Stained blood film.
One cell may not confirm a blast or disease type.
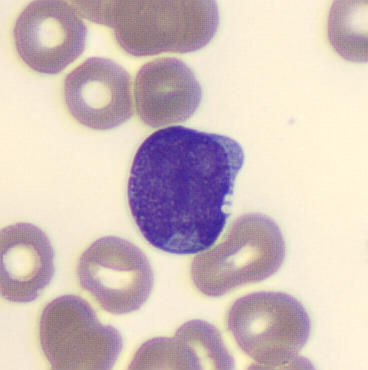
The cell is a myeloblast.